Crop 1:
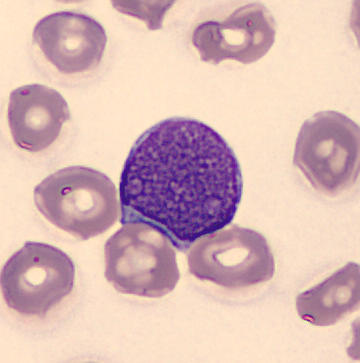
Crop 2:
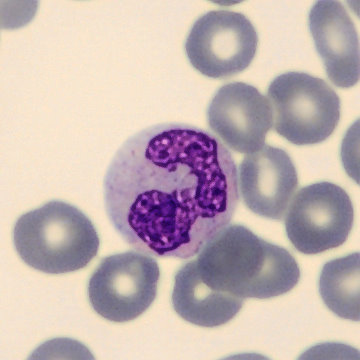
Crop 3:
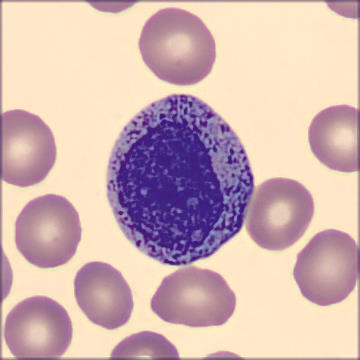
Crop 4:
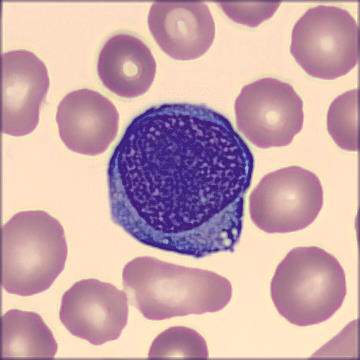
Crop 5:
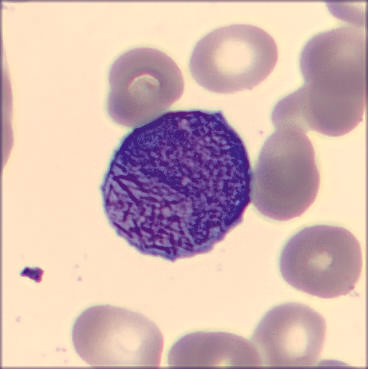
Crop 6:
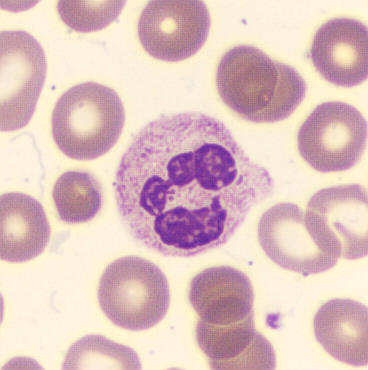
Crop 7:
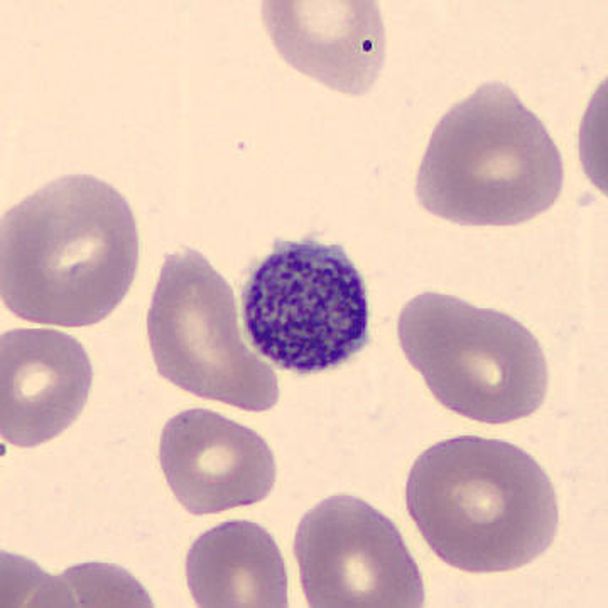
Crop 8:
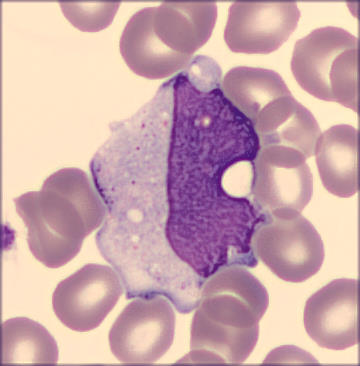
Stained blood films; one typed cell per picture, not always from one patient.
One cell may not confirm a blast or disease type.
Crop 1: undifferentiated blast
Crop 2: neutrophil
Crop 3: acute promyelocytic leukemia (AML-M3) cell
Crop 4: lymphoblast
Crop 5: acute promyelocytic leukemia (AML-M3) cell
Crop 6: neutrophil
Crop 7: giant platelet
Crop 8: monocyte